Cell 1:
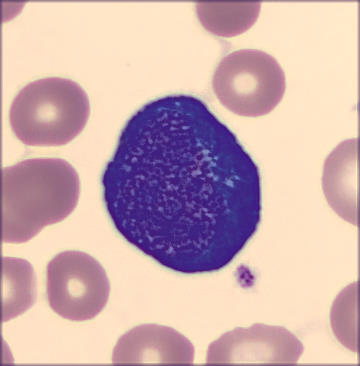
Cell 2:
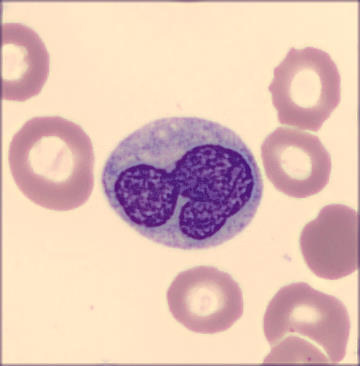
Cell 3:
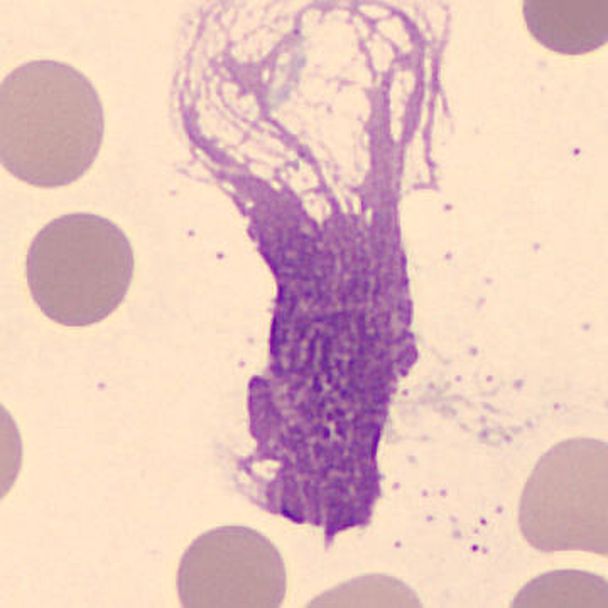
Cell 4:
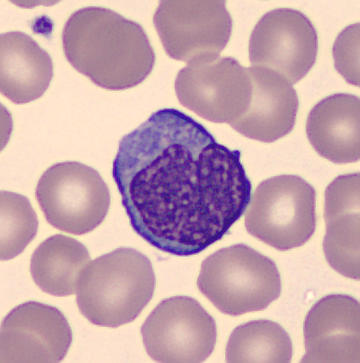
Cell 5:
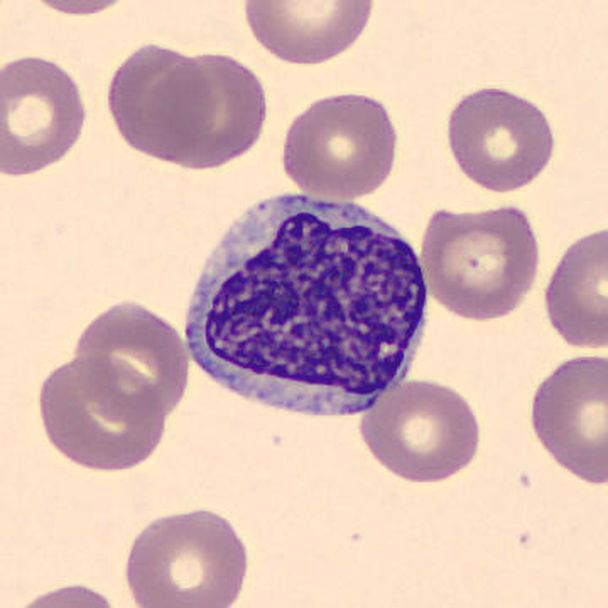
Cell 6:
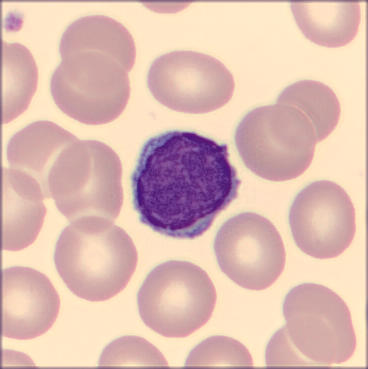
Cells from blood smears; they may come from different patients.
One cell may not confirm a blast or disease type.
Cell 1: hyperbasophilic/activated lymphocyte
Cell 2: monocyte
Cell 3: lysed cell
Cell 4: hyperbasophilic/activated lymphocyte
Cell 5: lymphocyte
Cell 6: lymphocyte